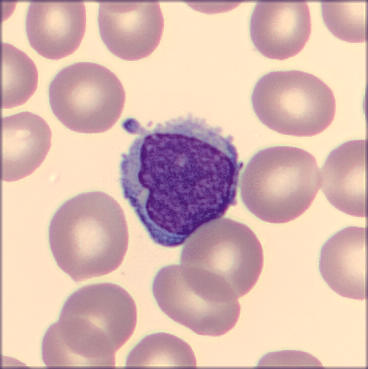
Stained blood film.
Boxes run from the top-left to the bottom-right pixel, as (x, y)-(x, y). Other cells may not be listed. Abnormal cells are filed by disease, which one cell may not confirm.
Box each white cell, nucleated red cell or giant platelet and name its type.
Lymphocyte: (117, 114)-(240, 247)